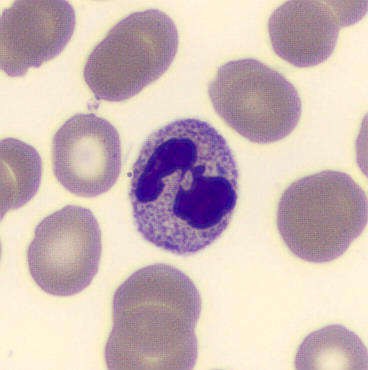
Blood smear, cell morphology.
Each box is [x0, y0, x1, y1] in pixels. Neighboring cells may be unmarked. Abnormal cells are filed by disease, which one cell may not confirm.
Neutrophil: [126, 115, 242, 260]